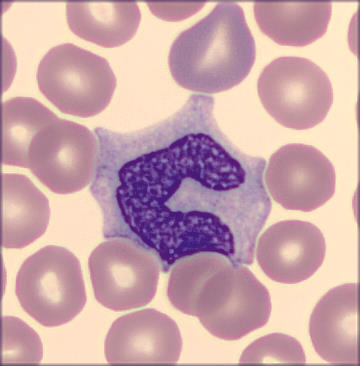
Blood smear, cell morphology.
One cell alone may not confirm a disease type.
Monocyte.